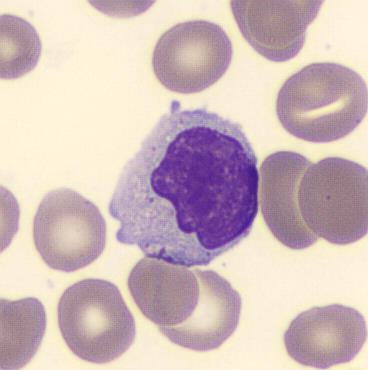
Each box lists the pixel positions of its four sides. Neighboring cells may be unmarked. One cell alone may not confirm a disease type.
Microscope photo of a blood film.
Hyperbasophilic/activated lymphocyte: left=108, top=106, right=262, bottom=268